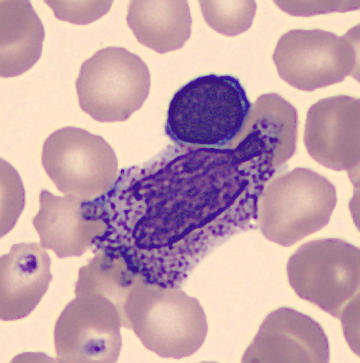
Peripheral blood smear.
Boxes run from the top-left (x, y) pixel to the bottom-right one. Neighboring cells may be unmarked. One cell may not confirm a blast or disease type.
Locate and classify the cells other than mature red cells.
Metamyelocyte: (83, 128) to (266, 279)
Lymphocyte: (151, 77) to (279, 136)